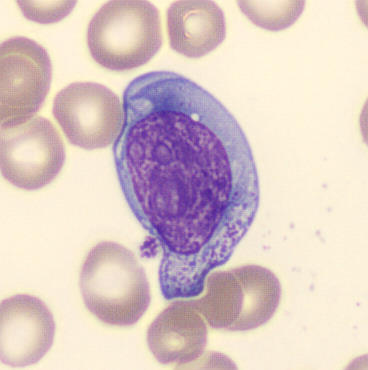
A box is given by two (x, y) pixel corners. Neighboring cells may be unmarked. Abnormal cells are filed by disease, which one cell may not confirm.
Blood smear, cell morphology.
(111, 64)-(263, 299): hyperbasophilic/activated lymphocyte